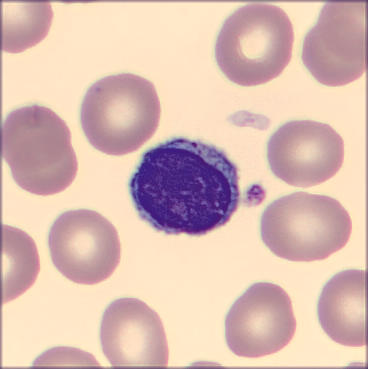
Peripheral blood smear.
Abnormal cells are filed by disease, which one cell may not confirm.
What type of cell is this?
The cell is a lymphocyte.